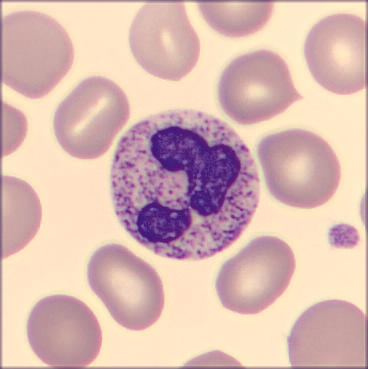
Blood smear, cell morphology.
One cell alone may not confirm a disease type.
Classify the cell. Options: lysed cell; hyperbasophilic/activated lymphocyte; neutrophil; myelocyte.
This is a neutrophil.